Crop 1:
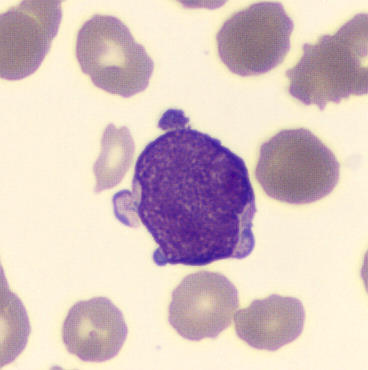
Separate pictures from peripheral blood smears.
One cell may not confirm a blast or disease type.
Acute promyelocytic leukemia (AML-M3) cell.
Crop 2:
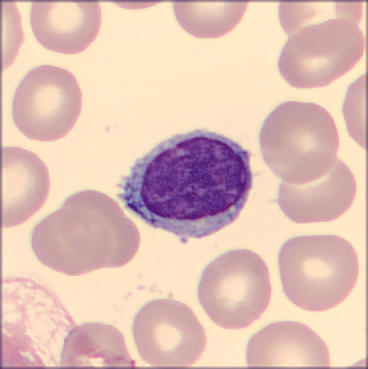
Lymphocyte.
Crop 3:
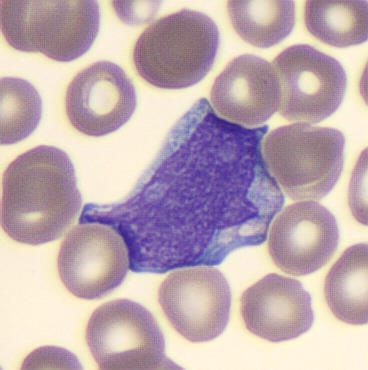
Myeloblast.
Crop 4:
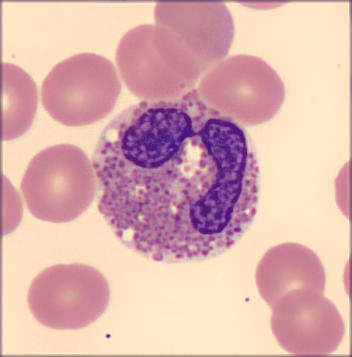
Eosinophil.
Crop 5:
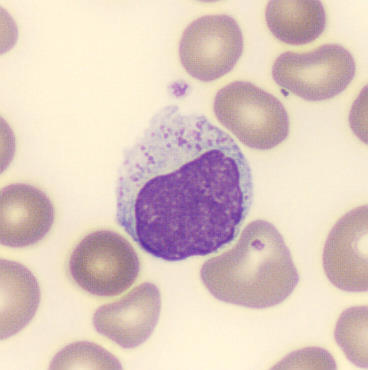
Large granular lymphocyte.
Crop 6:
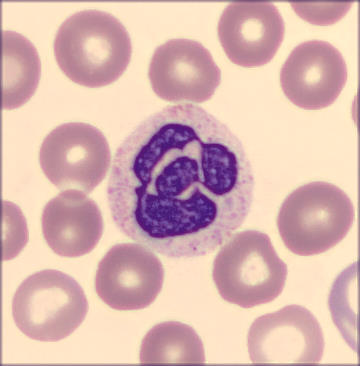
Neutrophil.